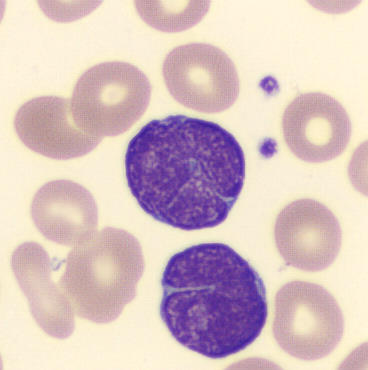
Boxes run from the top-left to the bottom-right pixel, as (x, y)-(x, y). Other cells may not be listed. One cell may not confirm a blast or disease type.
Microscope photo of a blood film.
Mantle cell lymphoma cell: (123, 112)-(248, 232)
Mantle cell lymphoma cell: (157, 238)-(270, 361)